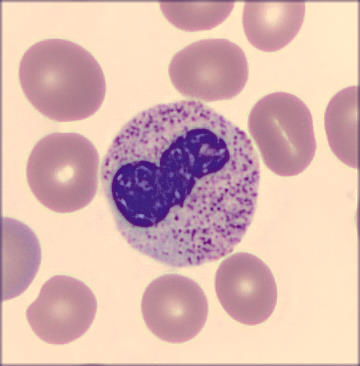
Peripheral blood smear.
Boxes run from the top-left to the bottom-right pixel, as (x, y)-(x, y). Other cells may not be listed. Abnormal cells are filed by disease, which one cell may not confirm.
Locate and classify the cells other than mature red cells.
Neutrophil: (101, 99)-(261, 269)